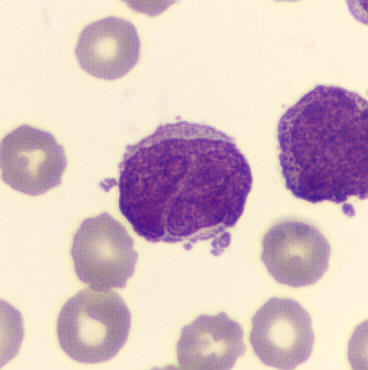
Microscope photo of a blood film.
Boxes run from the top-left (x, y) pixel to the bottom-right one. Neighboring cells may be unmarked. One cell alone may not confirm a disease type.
(115, 116) to (254, 248): acute promyelocytic leukemia (AML-M3) cell
(267, 68) to (368, 196): acute promyelocytic leukemia (AML-M3) cell